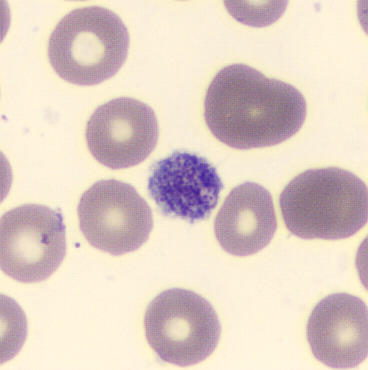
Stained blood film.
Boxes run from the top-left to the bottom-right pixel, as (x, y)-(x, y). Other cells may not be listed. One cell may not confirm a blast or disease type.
Giant platelet: (147, 150)-(223, 223)